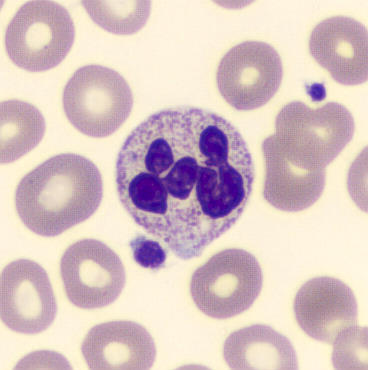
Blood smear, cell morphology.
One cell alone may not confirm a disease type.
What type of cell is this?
The cell is a neutrophil.